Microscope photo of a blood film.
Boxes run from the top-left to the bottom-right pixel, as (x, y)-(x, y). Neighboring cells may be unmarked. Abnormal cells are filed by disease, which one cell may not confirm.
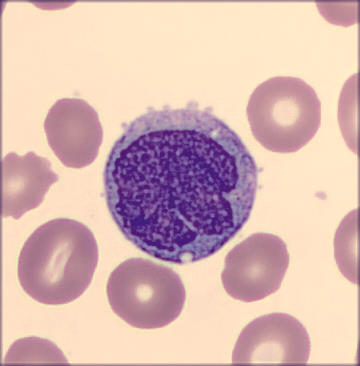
Monocyte: (101, 104)-(259, 265)